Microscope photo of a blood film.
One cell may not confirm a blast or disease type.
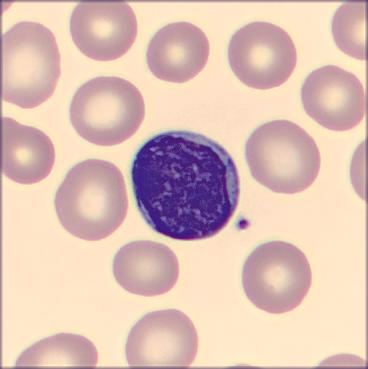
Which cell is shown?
This is a chronic lymphocytic leukemia cell.